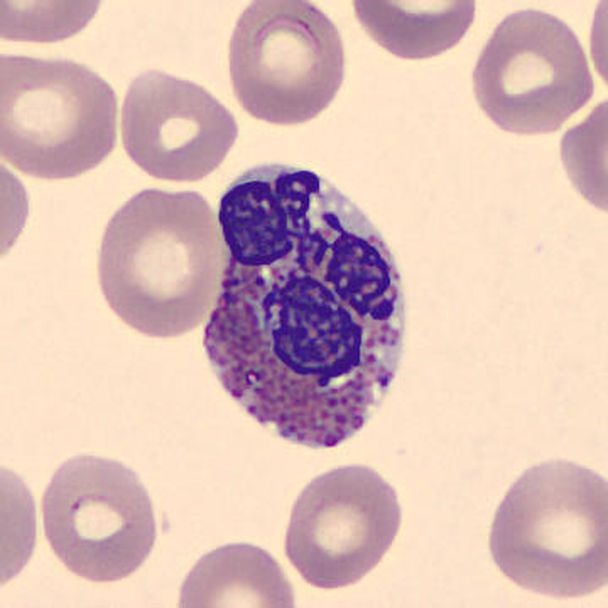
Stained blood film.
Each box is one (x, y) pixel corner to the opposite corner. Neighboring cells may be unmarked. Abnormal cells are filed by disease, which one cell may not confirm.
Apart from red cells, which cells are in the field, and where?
Eosinophil: (201, 162) to (413, 449)